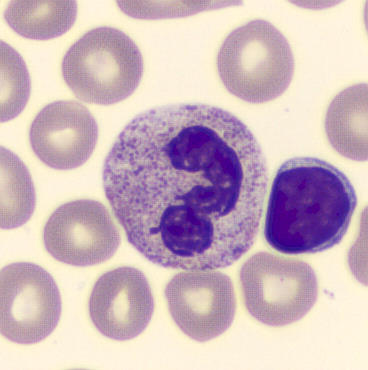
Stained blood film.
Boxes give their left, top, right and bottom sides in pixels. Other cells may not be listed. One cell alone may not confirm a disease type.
left=100, top=100, right=269, bottom=272: neutrophil
left=263, top=152, right=356, bottom=256: lymphocyte